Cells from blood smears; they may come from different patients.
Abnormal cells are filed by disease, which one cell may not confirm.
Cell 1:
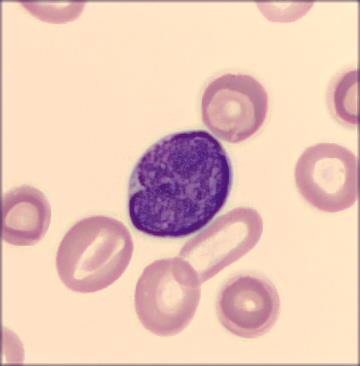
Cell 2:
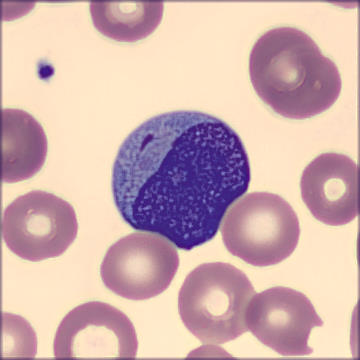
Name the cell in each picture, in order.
Cell 1: chronic lymphocytic leukemia cell
Cell 2: myeloblast